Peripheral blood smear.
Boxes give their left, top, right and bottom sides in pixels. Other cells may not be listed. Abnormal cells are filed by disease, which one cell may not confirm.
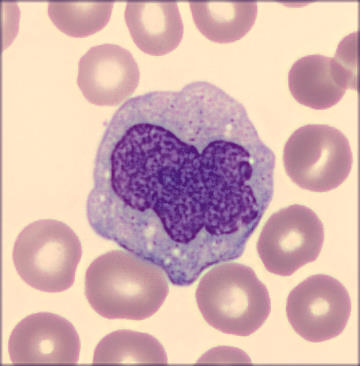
left=88, top=82, right=272, bottom=287: monocyte